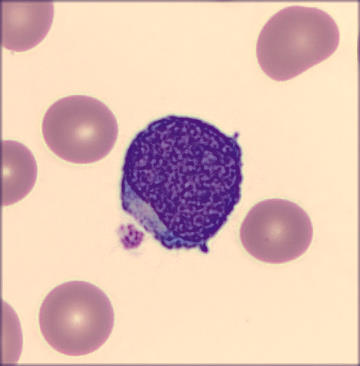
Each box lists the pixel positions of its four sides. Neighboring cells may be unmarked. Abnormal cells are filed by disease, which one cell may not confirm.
Blood smear, cell morphology.
Lymphoblast: left=117, top=113, right=245, bottom=252